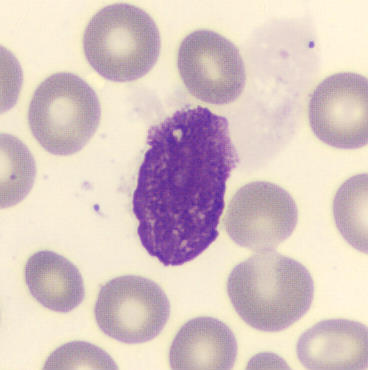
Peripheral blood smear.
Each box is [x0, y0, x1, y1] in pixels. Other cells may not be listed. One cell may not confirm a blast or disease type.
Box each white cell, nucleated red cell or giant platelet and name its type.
Lysed cell: [128, 104, 239, 269]